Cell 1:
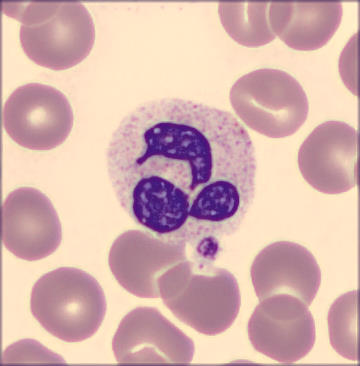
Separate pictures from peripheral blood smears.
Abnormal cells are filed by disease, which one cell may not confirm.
Neutrophil.
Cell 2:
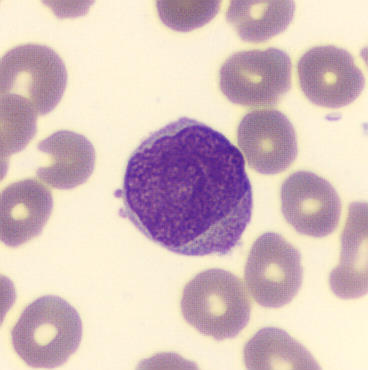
Acute promyelocytic leukemia (AML-M3) cell.